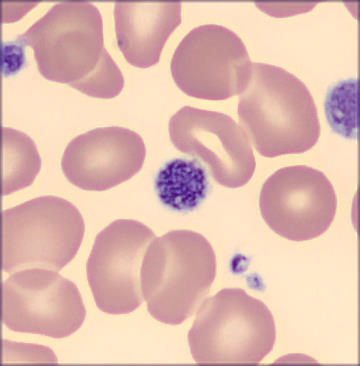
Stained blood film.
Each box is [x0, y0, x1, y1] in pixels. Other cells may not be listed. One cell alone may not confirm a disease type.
Giant platelet: [148, 139, 214, 212]